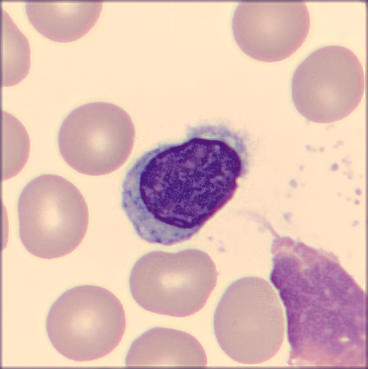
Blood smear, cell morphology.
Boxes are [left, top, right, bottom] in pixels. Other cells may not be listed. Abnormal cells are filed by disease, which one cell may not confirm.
Chronic lymphocytic leukemia cell: [119, 123, 248, 248]
Lysed cell: [265, 215, 367, 367]